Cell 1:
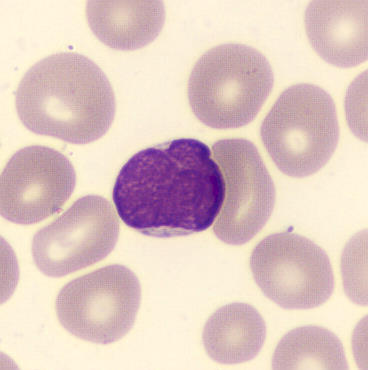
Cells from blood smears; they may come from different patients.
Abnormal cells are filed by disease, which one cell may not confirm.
Mantle cell lymphoma cell.
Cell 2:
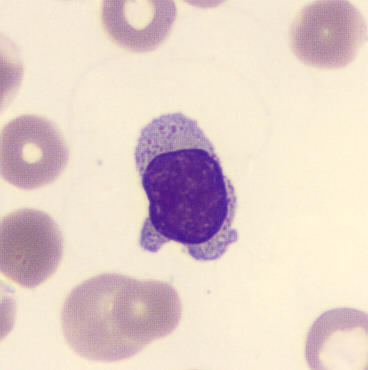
Large granular lymphocyte.
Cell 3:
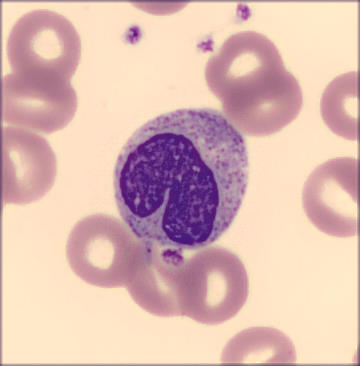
Metamyelocyte.